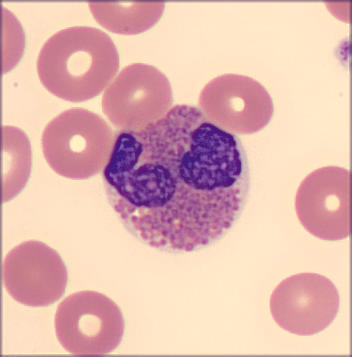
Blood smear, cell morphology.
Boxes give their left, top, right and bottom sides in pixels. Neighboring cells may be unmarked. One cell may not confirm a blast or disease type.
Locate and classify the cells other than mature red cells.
Eosinophil: left=101, top=102, right=250, bottom=252